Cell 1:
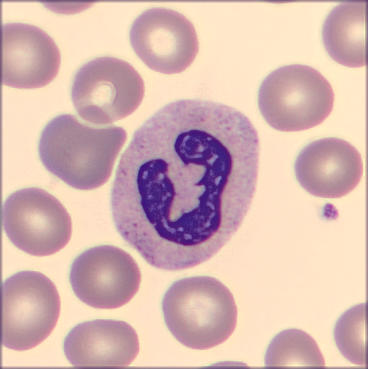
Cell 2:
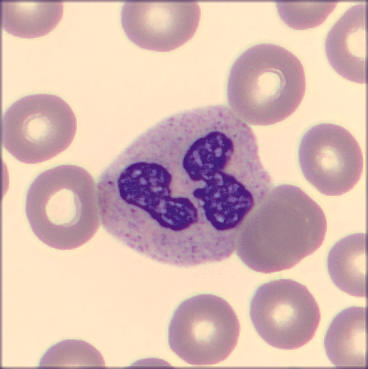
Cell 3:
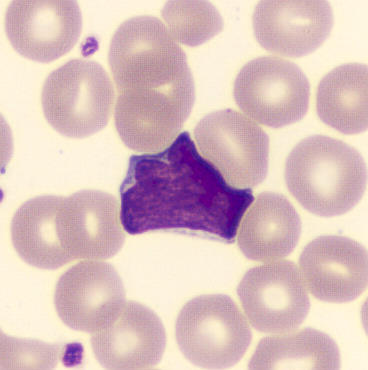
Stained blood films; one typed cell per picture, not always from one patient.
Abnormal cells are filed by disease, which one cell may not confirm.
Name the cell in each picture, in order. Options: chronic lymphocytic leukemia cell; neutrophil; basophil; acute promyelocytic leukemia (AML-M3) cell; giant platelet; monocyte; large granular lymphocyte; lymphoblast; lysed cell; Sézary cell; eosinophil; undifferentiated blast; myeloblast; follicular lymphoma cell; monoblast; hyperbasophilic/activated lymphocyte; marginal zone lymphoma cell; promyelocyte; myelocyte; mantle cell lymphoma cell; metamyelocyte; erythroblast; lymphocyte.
Cell 1: neutrophil
Cell 2: neutrophil
Cell 3: follicular lymphoma cell